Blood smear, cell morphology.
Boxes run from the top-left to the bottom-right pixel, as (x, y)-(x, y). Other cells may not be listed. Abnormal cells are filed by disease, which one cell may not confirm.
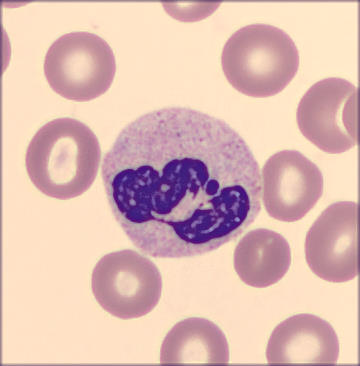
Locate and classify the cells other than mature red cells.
Neutrophil: (103, 104)-(263, 259)